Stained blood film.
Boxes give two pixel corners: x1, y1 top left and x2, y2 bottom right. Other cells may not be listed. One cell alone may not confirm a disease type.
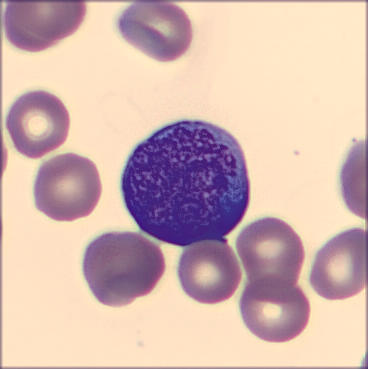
Lymphoblast: x1=117 y1=117 x2=252 y2=247